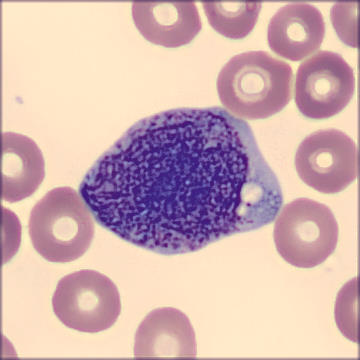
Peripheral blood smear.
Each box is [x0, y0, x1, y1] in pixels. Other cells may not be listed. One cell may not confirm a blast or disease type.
[79, 104, 284, 257]: acute promyelocytic leukemia (AML-M3) cell